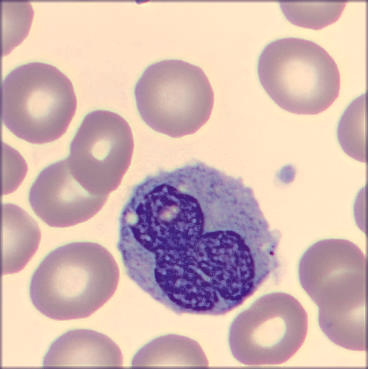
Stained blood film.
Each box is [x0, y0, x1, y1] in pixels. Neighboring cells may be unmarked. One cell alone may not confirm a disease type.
Monocyte: [115, 159, 279, 317]